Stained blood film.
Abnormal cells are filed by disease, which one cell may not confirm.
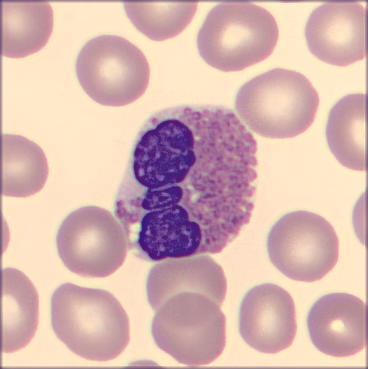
Classified as an eosinophil.